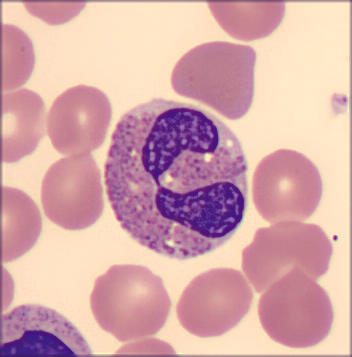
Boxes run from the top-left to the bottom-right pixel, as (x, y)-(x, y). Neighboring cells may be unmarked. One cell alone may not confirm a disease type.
Stained blood film.
(2, 301)-(96, 355): eosinophil
(103, 97)-(249, 260): eosinophil